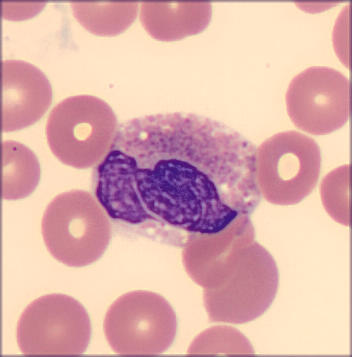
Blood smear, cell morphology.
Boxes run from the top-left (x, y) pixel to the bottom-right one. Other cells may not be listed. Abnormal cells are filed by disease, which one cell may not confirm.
(91, 110) to (262, 254): eosinophil